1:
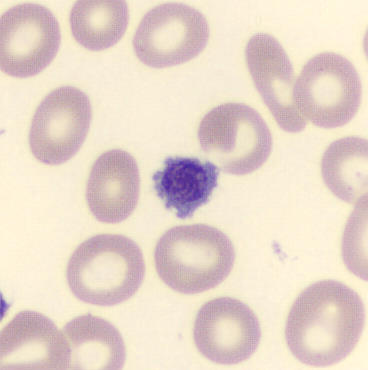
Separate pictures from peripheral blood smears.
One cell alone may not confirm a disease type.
Giant platelet.
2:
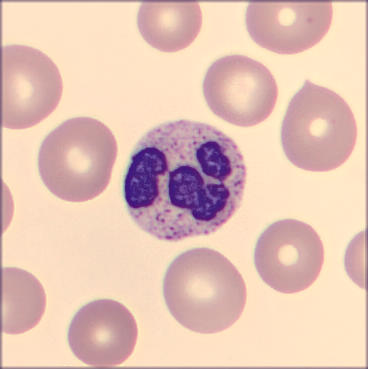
Neutrophil.
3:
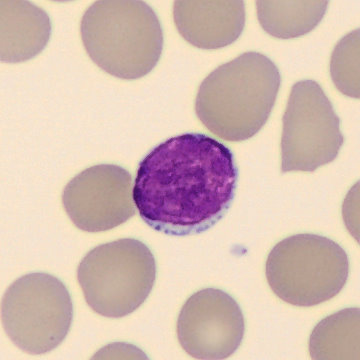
Chronic lymphocytic leukemia cell.
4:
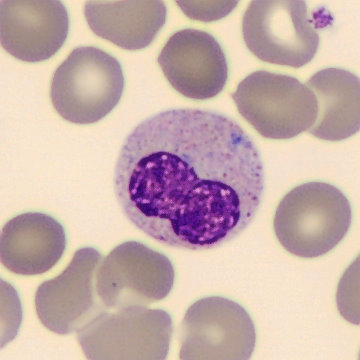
Metamyelocyte.
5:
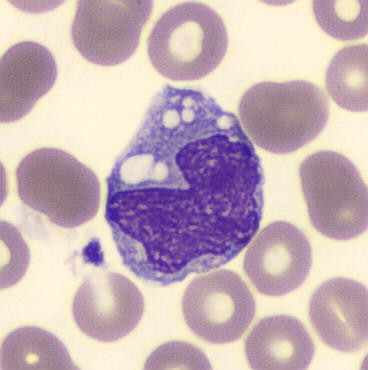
Monocyte.
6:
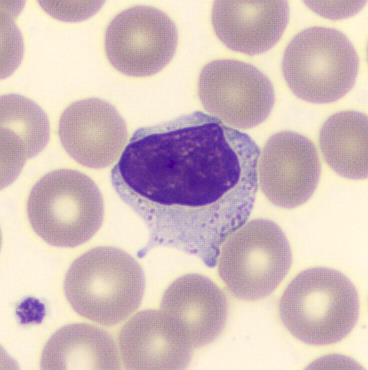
Large granular lymphocyte.